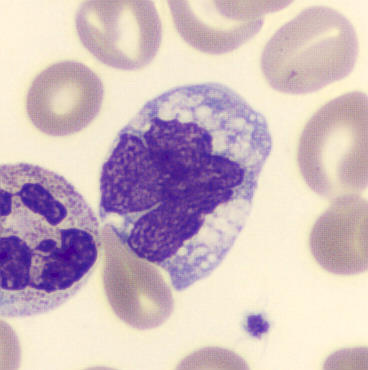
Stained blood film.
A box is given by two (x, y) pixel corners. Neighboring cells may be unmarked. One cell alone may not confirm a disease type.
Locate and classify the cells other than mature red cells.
Neutrophil: (0, 158)-(102, 318)
Monocyte: (94, 78)-(268, 294)